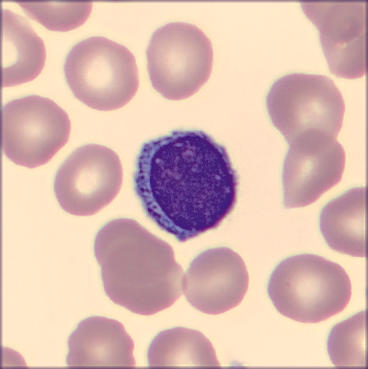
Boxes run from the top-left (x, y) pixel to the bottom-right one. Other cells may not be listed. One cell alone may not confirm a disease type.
Microscope photo of a blood film.
(132, 126) to (237, 241): lymphocyte